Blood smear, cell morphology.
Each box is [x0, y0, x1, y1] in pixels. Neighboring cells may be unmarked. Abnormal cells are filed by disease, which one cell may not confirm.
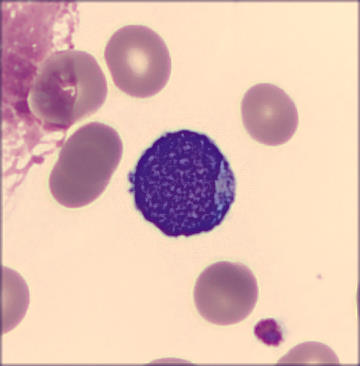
[127, 125, 238, 239]: lymphoblast